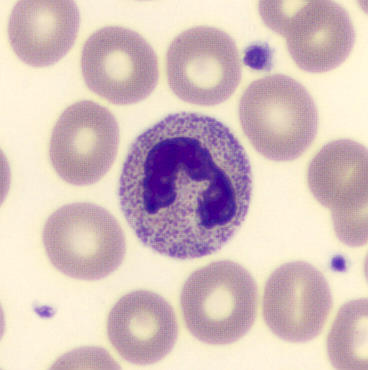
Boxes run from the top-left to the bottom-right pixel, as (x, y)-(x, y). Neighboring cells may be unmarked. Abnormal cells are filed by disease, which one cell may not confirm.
Stained blood film.
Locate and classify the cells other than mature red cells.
Neutrophil: (115, 109)-(257, 262)